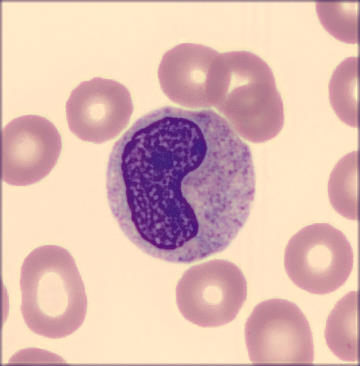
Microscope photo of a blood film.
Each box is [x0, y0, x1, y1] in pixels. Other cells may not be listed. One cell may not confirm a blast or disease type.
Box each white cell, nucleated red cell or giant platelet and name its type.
Metamyelocyte: [103, 106, 255, 264]